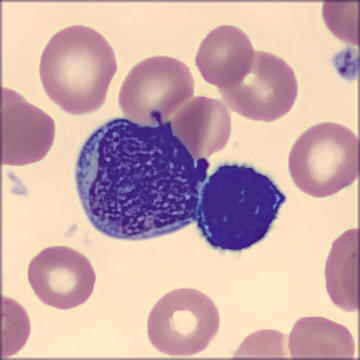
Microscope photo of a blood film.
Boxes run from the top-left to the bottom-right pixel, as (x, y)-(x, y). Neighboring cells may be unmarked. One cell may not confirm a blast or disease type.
(72, 114)-(205, 242): undifferentiated blast
(196, 168)-(277, 244): lymphocyte